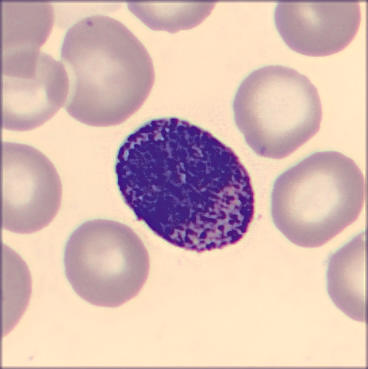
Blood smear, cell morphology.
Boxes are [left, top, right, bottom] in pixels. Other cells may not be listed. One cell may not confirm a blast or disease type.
Basophil: [112, 115, 256, 255]